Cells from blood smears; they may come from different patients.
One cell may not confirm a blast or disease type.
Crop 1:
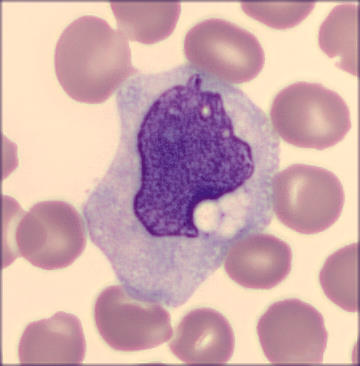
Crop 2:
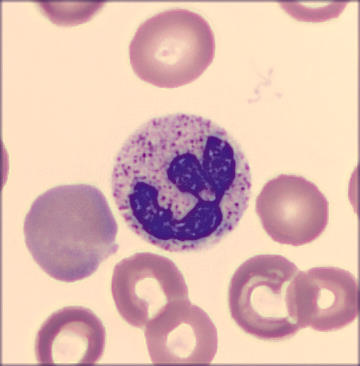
Crop 1: monocyte
Crop 2: neutrophil